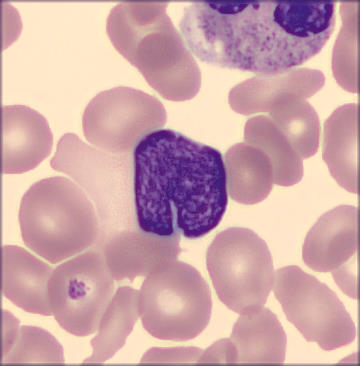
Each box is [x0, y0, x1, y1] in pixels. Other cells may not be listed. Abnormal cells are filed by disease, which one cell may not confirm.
Stained blood film.
Lymphoblast: [131, 126, 227, 237]